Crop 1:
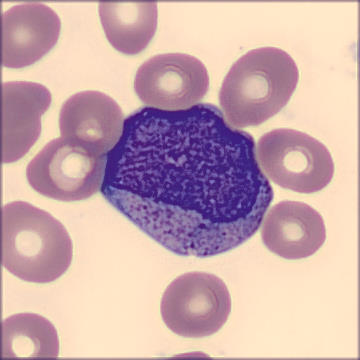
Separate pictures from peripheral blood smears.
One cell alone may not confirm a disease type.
Acute promyelocytic leukemia (AML-M3) cell.
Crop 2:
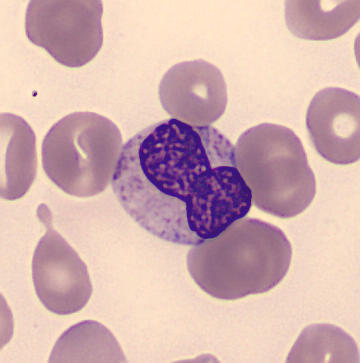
Metamyelocyte.
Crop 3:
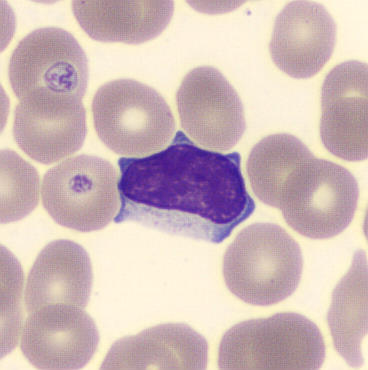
Hyperbasophilic/activated lymphocyte.
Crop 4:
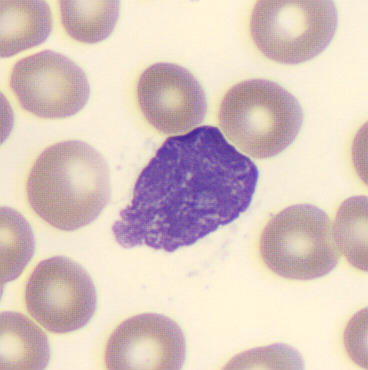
Lysed cell.